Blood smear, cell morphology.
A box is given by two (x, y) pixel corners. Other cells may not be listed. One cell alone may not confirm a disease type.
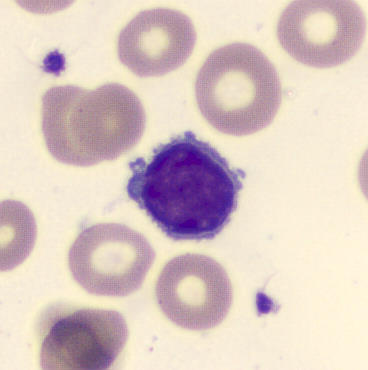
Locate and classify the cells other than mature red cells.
Lymphocyte: (127, 130)-(244, 242)